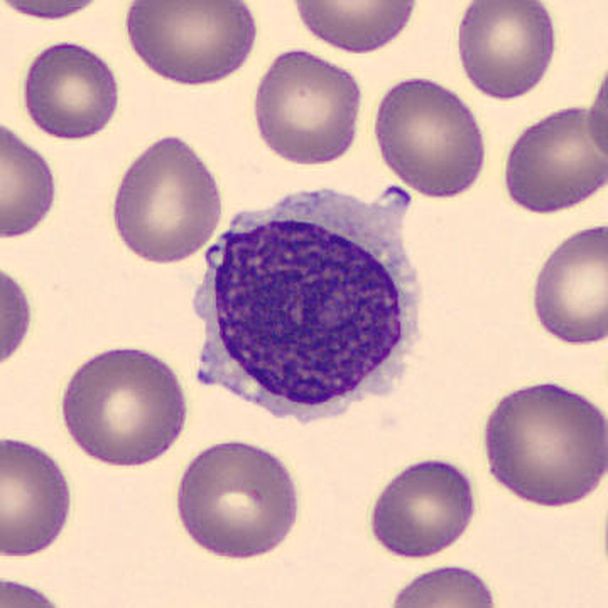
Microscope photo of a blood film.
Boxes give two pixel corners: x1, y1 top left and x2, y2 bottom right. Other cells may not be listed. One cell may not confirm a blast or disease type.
Marginal zone lymphoma cell: x1=193 y1=186 x2=425 y2=428